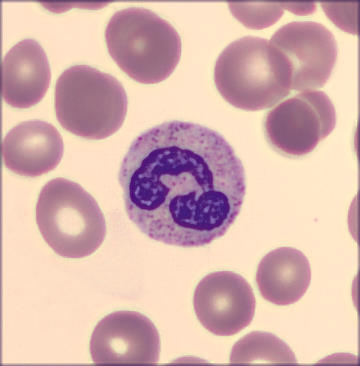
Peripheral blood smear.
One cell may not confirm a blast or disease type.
This is a neutrophil.